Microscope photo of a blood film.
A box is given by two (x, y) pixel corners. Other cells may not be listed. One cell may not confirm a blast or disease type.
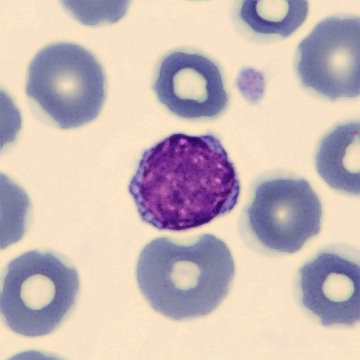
(127, 130)-(240, 235): chronic lymphocytic leukemia cell